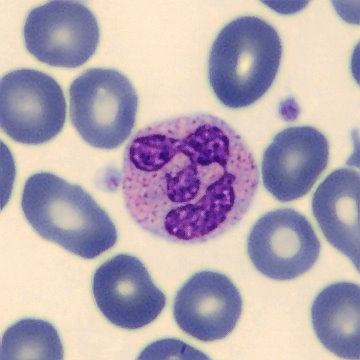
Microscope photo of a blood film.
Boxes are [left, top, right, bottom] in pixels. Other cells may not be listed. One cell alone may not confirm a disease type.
Neutrophil: [121, 111, 259, 247]